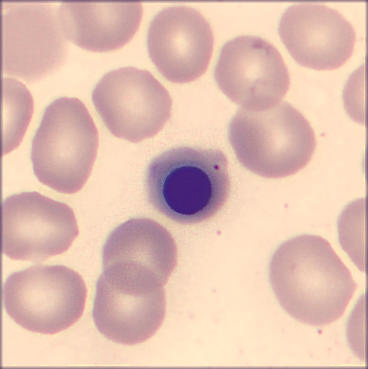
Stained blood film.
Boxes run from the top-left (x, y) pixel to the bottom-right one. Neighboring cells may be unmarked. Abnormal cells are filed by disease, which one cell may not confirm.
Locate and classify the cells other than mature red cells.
Erythroblast: (143, 146) to (232, 224)